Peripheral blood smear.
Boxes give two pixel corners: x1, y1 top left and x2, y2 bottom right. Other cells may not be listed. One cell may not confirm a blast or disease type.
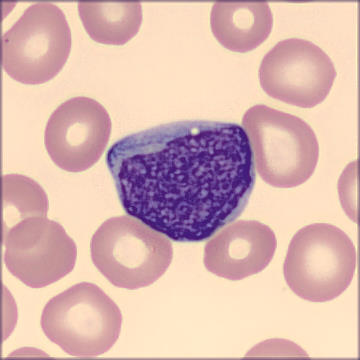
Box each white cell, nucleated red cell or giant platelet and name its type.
Undifferentiated blast: x1=106 y1=116 x2=257 y2=243